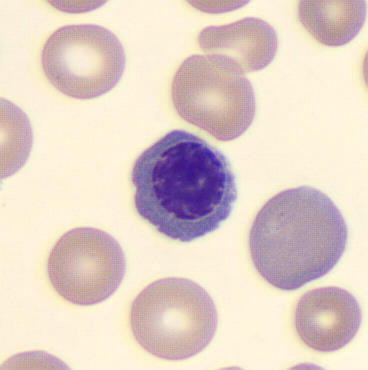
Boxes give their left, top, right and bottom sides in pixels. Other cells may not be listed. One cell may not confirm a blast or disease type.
Stained blood film.
Erythroblast: left=130, top=127, right=240, bottom=242